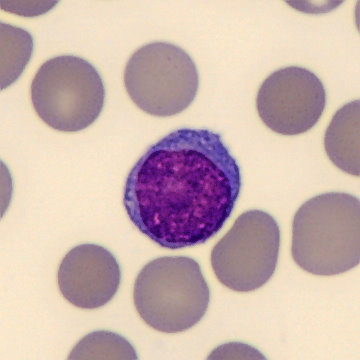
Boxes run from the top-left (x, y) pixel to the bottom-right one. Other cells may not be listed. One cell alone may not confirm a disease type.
Microscope photo of a blood film.
(121, 123) to (244, 252): lymphocyte